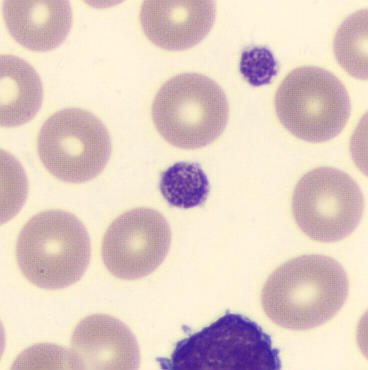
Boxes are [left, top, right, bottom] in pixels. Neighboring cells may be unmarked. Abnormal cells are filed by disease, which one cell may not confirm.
Blood smear, cell morphology.
Giant platelet: [126, 151, 258, 211]